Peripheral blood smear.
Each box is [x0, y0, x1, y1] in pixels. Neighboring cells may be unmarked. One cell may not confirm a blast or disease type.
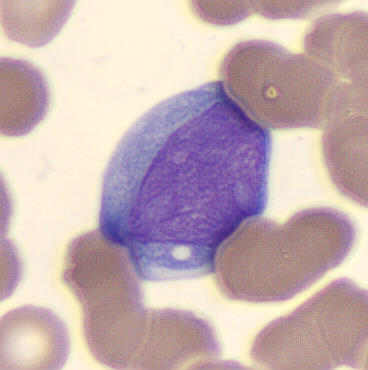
Monoblast: [94, 76, 276, 286]